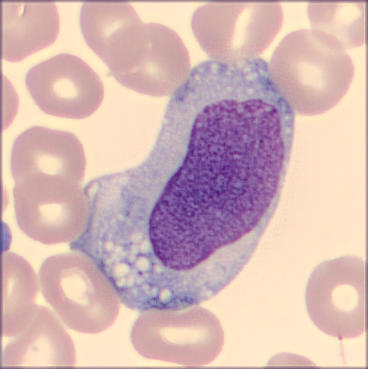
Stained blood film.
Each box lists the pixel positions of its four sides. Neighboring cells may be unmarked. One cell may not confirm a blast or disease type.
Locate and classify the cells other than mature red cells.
Monoblast: left=93, top=50, right=292, bottom=312